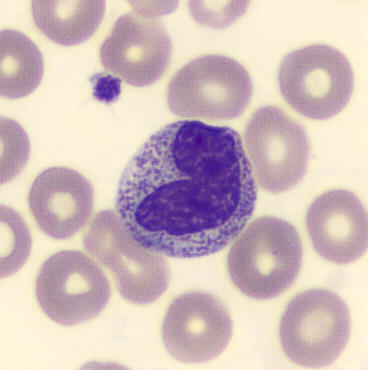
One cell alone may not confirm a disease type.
Peripheral blood smear.
Classified as a metamyelocyte.